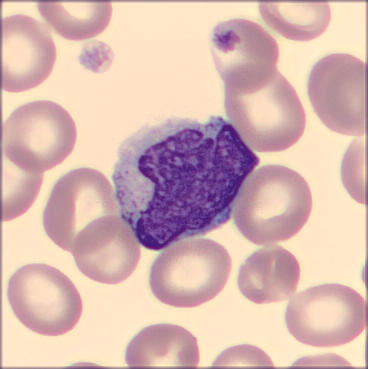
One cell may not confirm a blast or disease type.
Stained blood film.
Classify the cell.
Lymphoblast.